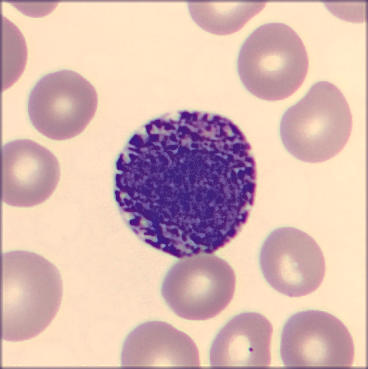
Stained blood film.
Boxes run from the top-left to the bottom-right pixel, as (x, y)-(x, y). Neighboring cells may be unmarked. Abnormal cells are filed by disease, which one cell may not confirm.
Basophil: (110, 105)-(259, 258)